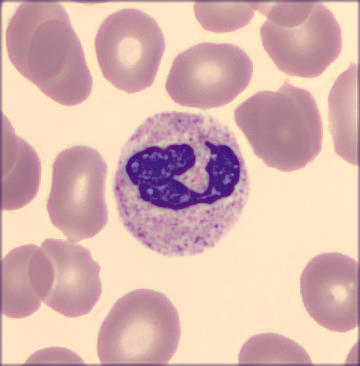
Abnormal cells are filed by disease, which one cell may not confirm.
Blood smear, cell morphology.
Neutrophil.